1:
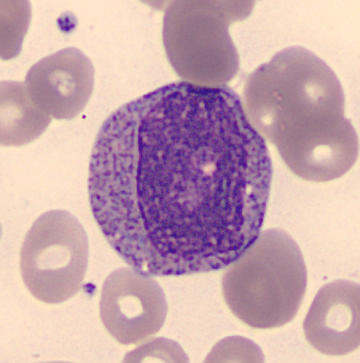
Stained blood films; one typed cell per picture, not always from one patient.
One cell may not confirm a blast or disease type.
Promyelocyte.
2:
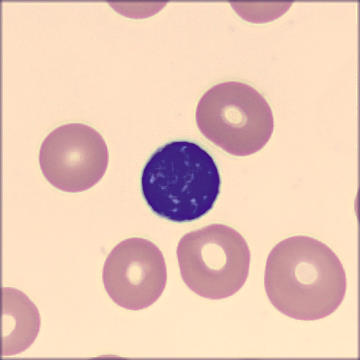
Chronic lymphocytic leukemia cell.
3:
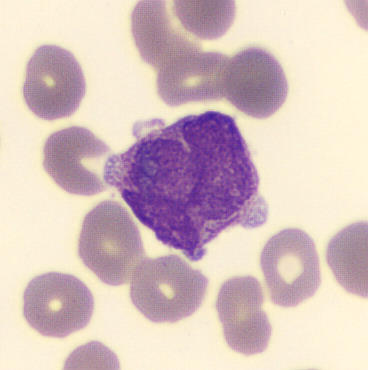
Acute promyelocytic leukemia (AML-M3) cell.